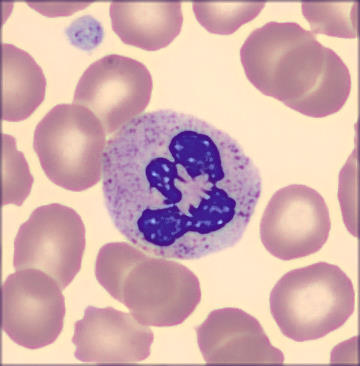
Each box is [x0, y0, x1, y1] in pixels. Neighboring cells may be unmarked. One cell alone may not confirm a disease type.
Blood smear, cell morphology.
Neutrophil: [99, 107, 261, 260]